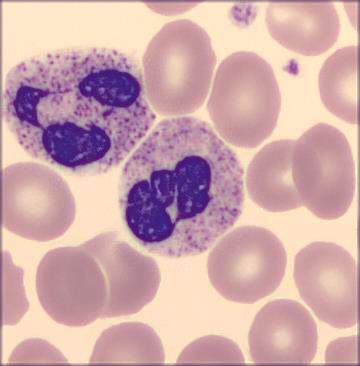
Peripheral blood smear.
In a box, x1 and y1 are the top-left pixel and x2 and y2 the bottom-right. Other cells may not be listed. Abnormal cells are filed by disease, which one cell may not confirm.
x1=1 y1=43 x2=153 y2=176: neutrophil
x1=117 y1=117 x2=245 y2=258: neutrophil